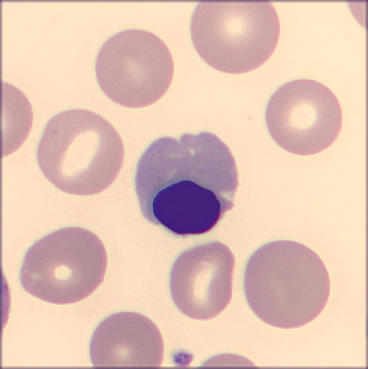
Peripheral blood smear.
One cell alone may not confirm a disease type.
Erythroblast.